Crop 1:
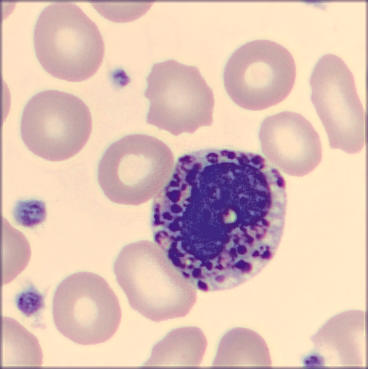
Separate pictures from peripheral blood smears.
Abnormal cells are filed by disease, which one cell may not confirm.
Basophil.
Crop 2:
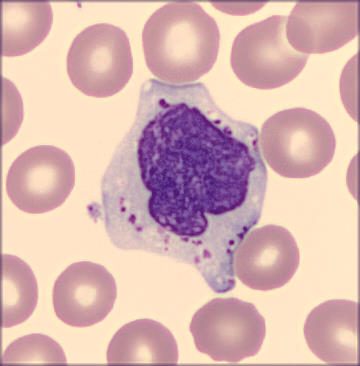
Large granular lymphocyte.
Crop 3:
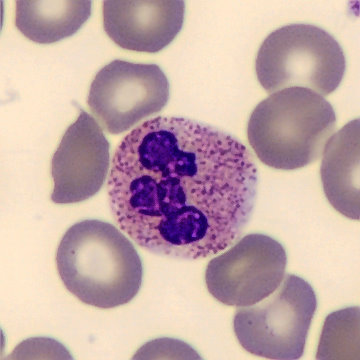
Neutrophil.
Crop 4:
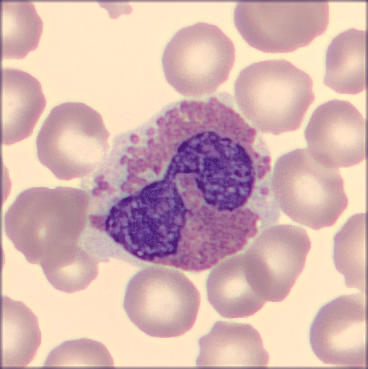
Eosinophil.
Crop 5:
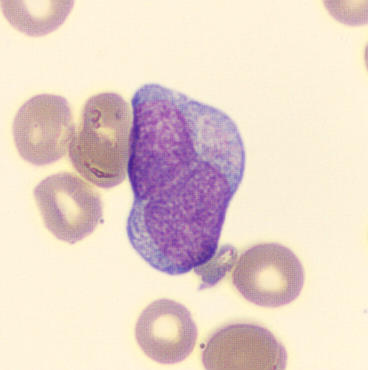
Acute promyelocytic leukemia (AML-M3) cell.
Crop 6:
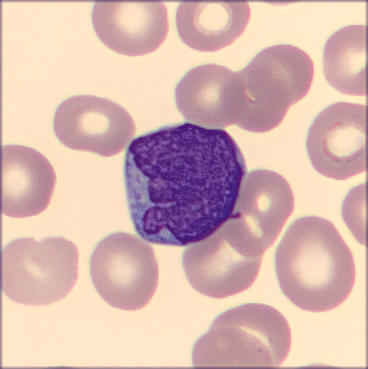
Lymphoblast.